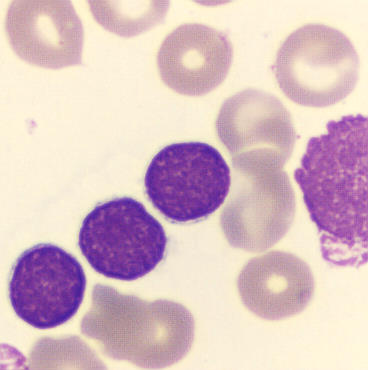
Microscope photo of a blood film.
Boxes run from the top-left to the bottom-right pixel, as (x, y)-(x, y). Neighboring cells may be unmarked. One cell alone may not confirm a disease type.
4 cells are marked: follicular lymphoma cell (3) and lysed cell (1).
(5, 241)-(86, 330): follicular lymphoma cell
(76, 194)-(168, 280): follicular lymphoma cell
(142, 137)-(232, 222): follicular lymphoma cell
(272, 92)-(368, 263): lysed cell